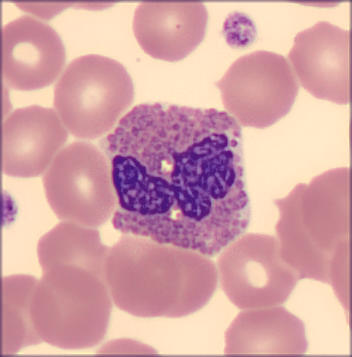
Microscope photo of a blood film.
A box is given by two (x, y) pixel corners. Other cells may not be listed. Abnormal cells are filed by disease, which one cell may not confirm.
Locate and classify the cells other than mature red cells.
Eosinophil: (105, 101)-(252, 257)